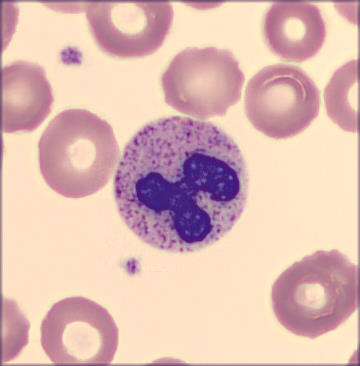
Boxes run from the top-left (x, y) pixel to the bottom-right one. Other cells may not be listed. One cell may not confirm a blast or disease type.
Blood smear, cell morphology.
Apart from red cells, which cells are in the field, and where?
Neutrophil: (111, 115) to (250, 256)